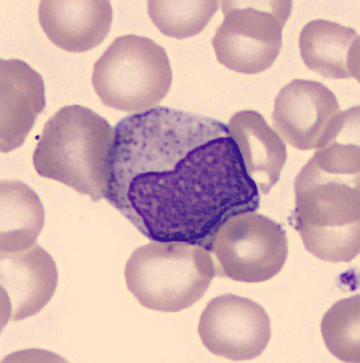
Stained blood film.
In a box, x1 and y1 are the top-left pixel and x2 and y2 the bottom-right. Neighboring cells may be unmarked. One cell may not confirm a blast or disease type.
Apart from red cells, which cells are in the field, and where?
Myelocyte: x1=96 y1=102 x2=258 y2=252